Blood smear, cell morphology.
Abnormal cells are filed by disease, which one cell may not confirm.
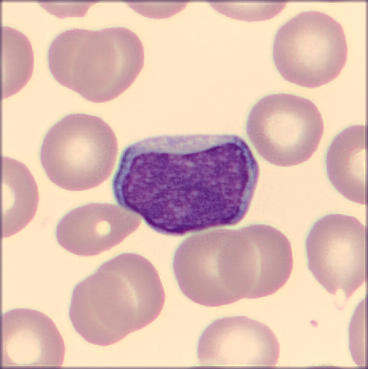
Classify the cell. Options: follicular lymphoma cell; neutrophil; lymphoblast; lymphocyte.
Lymphocyte.